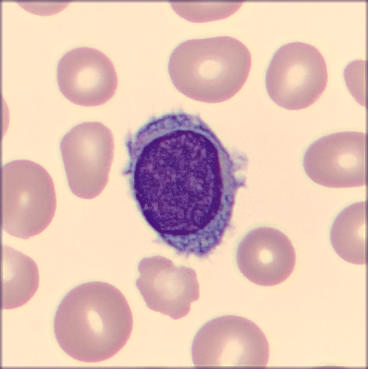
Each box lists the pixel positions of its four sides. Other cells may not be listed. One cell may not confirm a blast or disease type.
Microscope photo of a blood film.
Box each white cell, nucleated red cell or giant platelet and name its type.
Marginal zone lymphoma cell: left=123, top=107, right=242, bottom=259